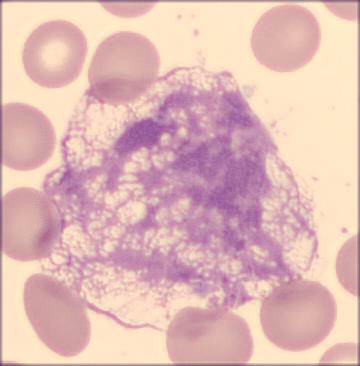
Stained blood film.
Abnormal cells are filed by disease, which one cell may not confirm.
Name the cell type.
Lysed cell.